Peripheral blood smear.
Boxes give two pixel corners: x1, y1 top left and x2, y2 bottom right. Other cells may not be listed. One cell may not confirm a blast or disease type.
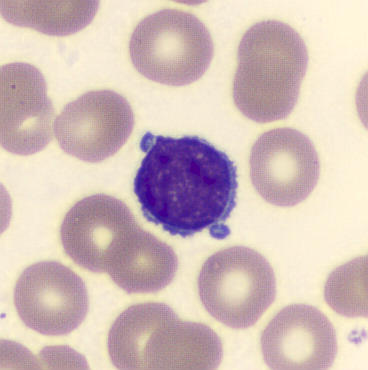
Lymphocyte: x1=131 y1=128 x2=241 y2=238